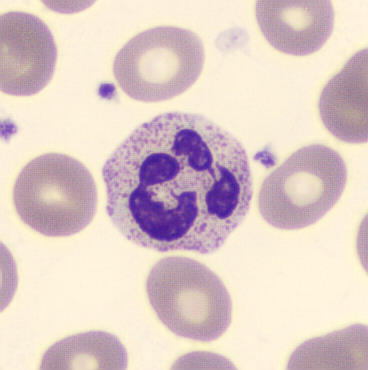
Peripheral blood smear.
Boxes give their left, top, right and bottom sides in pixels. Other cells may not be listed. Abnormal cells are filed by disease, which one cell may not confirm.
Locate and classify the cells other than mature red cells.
Neutrophil: left=100, top=107, right=254, bottom=257